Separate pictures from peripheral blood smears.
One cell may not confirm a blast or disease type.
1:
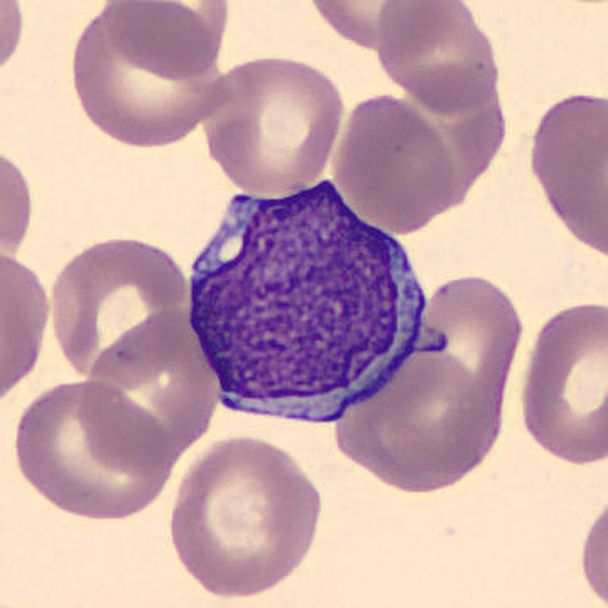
Myeloblast.
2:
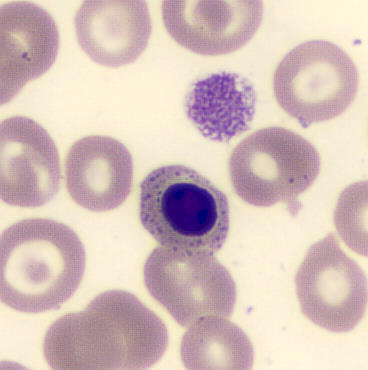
Erythroblast.